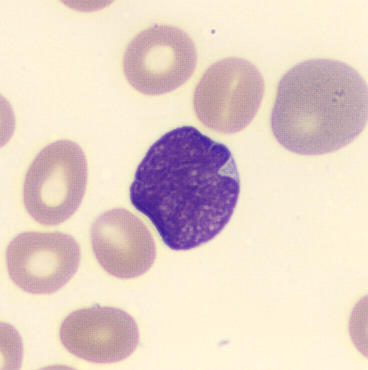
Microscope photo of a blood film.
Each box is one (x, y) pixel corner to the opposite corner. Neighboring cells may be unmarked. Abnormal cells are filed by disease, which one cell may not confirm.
Mantle cell lymphoma cell: (128, 123) to (243, 251)